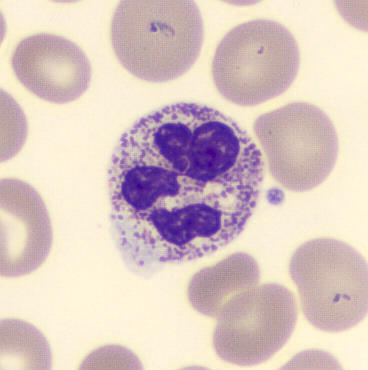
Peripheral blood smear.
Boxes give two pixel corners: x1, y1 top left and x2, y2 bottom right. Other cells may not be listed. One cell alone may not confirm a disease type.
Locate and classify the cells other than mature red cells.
Neutrophil: x1=103 y1=97 x2=264 y2=277